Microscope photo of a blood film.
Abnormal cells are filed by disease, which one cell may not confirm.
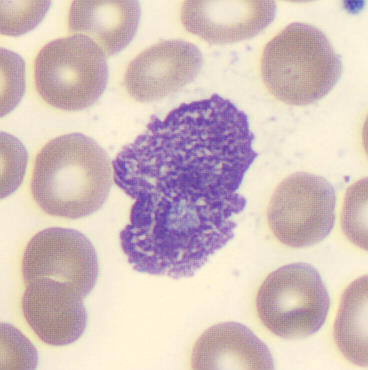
The cell is a lysed cell.